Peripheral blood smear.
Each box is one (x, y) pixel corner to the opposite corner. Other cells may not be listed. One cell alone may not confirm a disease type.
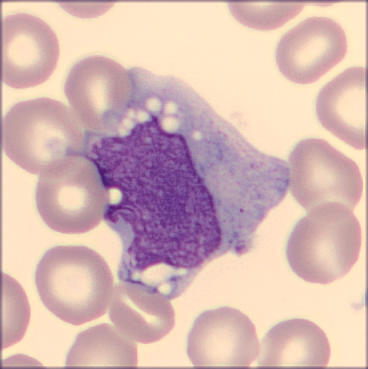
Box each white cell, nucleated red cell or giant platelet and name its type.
Monocyte: (85, 68) to (286, 303)